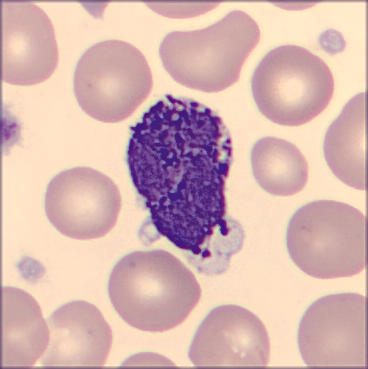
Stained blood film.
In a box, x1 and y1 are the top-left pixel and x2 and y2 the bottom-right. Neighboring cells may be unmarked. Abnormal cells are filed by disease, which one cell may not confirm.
Basophil: x1=123 y1=93 x2=242 y2=277